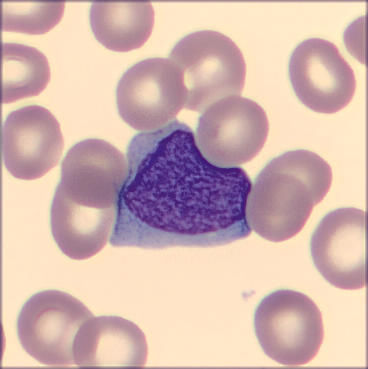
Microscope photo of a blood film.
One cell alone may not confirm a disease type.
Lymphocyte.